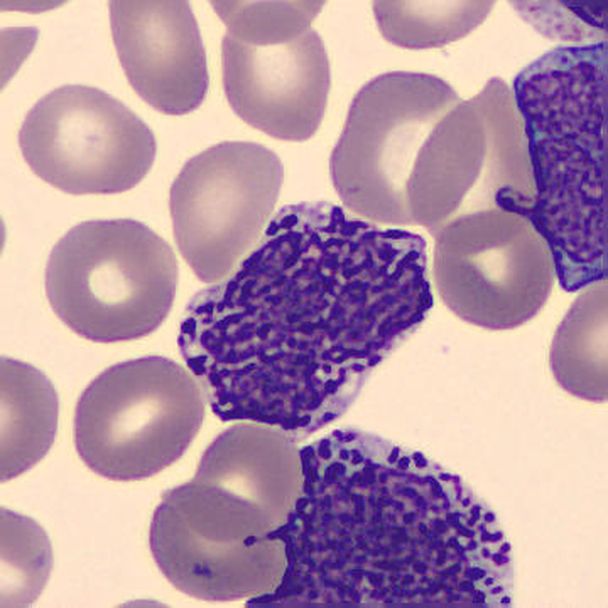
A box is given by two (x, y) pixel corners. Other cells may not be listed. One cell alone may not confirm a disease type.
Microscope photo of a blood film.
Basophil: (177, 197)-(435, 442)
Basophil: (223, 464)-(503, 608)